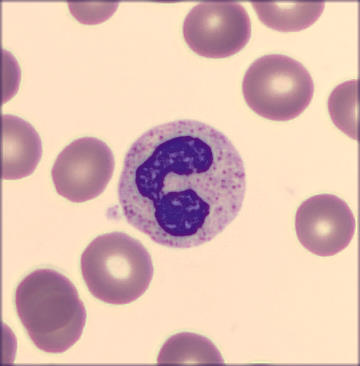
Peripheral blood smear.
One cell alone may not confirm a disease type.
Neutrophil.